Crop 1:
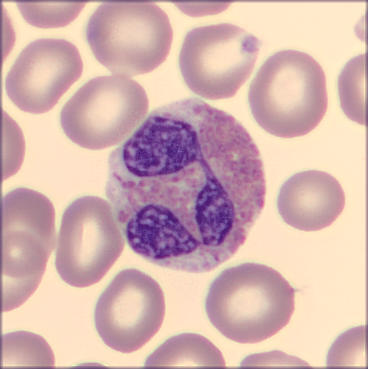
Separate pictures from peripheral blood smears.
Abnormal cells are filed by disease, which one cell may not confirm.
Eosinophil.
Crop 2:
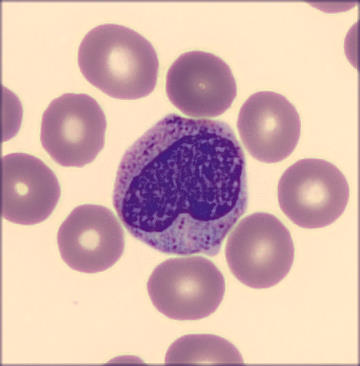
Metamyelocyte.
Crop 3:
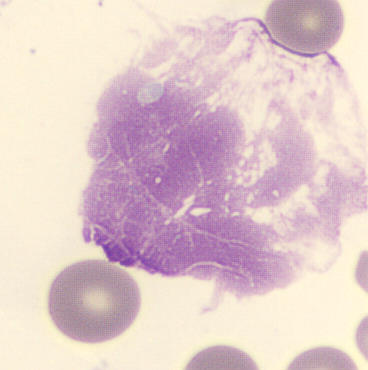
Lysed cell.
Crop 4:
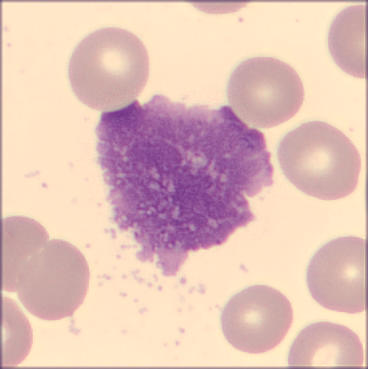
Lysed cell.
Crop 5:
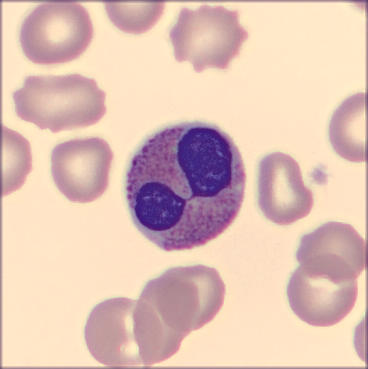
Eosinophil.
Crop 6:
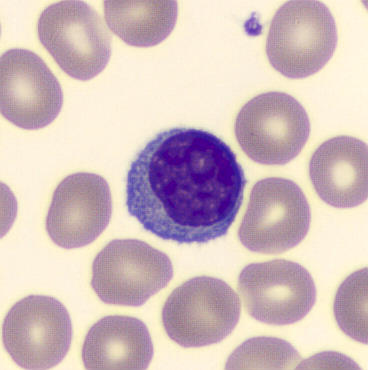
Lymphocyte.